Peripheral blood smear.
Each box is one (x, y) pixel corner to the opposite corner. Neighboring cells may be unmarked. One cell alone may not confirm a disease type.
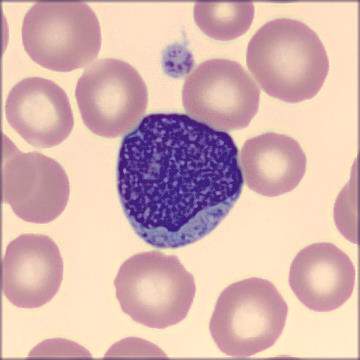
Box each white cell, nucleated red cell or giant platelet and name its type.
Myeloblast: (113, 111) to (244, 251)